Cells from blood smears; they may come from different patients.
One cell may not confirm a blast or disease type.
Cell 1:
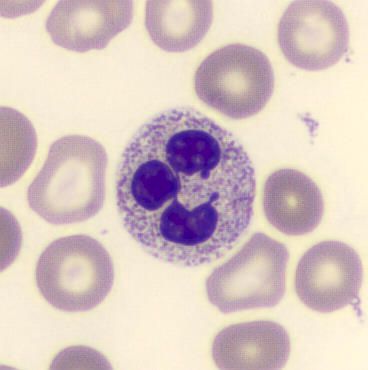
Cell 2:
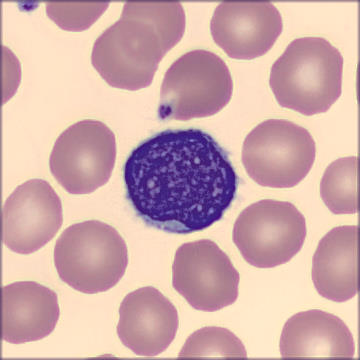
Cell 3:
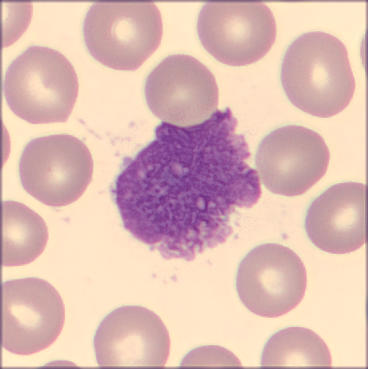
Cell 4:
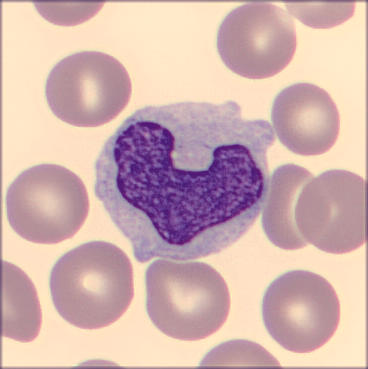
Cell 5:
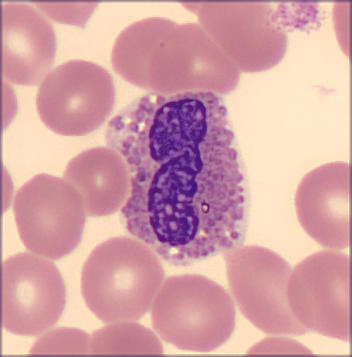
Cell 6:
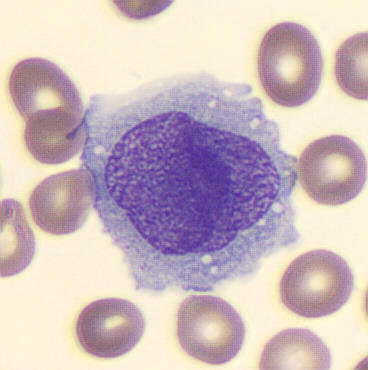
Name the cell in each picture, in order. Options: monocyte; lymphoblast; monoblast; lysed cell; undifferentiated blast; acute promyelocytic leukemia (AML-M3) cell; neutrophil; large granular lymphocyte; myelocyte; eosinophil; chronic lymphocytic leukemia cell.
Cell 1: neutrophil
Cell 2: chronic lymphocytic leukemia cell
Cell 3: lysed cell
Cell 4: monocyte
Cell 5: eosinophil
Cell 6: monoblast